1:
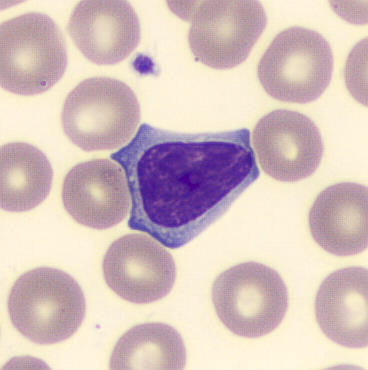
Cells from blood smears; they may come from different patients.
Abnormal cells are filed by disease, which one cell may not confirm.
Hyperbasophilic/activated lymphocyte.
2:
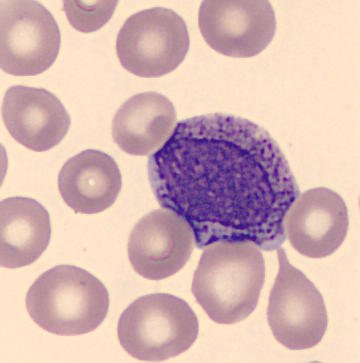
Myelocyte.
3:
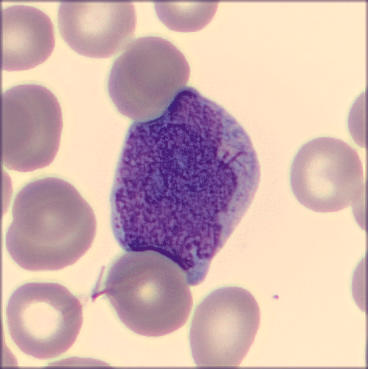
Acute promyelocytic leukemia (AML-M3) cell.
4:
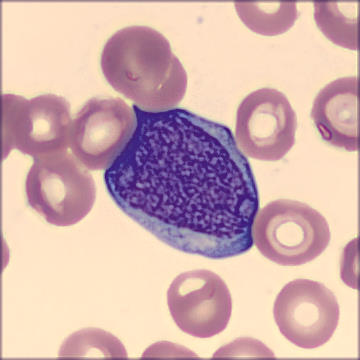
Undifferentiated blast.
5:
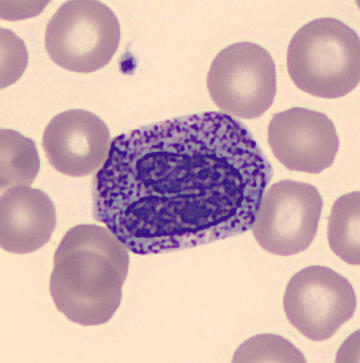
Metamyelocyte.
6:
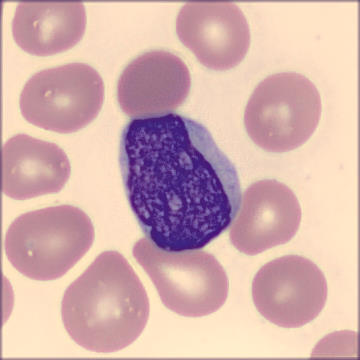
Undifferentiated blast.